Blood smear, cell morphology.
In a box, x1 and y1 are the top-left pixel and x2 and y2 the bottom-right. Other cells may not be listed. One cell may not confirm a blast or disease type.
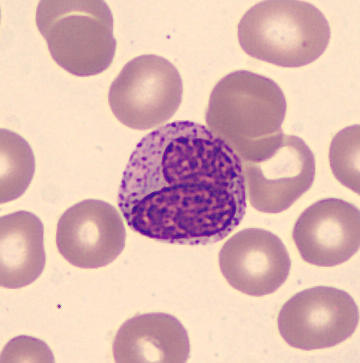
Metamyelocyte: x1=116 y1=118 x2=249 y2=248